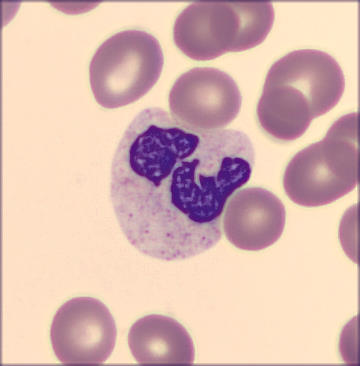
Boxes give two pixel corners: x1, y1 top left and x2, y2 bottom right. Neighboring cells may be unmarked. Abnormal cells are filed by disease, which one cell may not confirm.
Blood smear, cell morphology.
Neutrophil: x1=108 y1=107 x2=252 y2=263